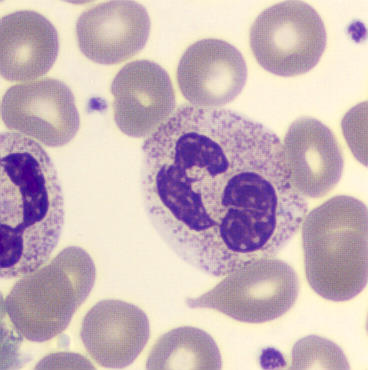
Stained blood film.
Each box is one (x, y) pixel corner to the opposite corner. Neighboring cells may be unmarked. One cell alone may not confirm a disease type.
(135, 102) to (307, 278): neutrophil